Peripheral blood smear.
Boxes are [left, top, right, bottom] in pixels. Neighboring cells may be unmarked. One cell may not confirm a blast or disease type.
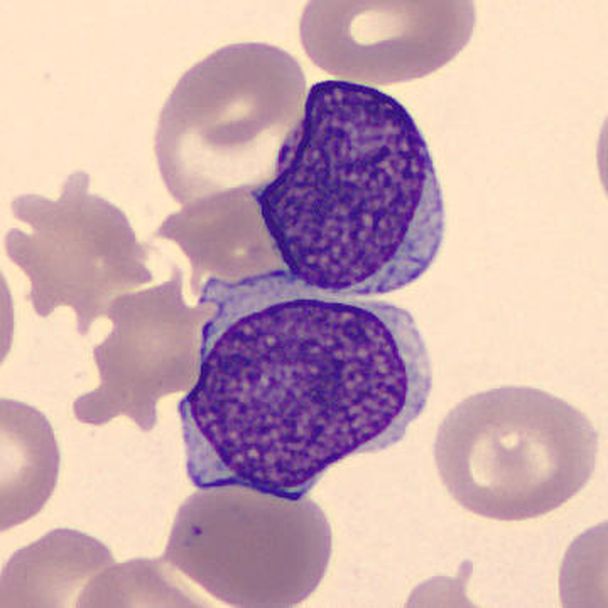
Myeloblast: [174, 264, 433, 500]
Myeloblast: [257, 80, 449, 300]